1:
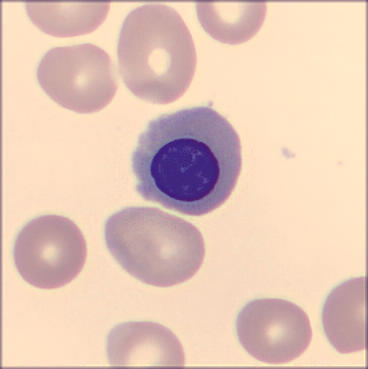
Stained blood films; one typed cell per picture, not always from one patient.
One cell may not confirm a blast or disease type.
Erythroblast.
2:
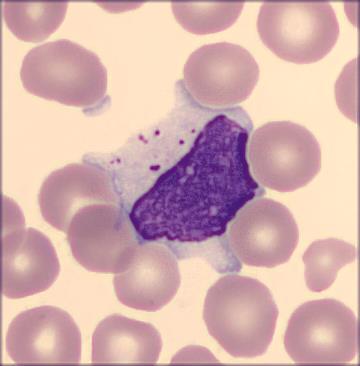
Large granular lymphocyte.
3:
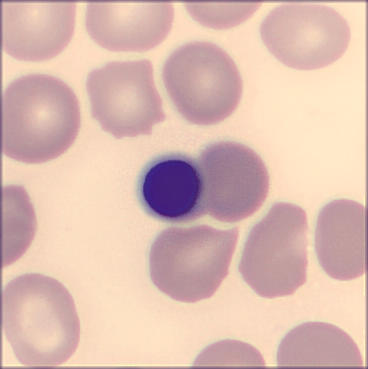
Erythroblast.
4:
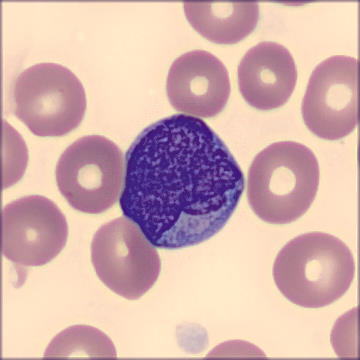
Acute promyelocytic leukemia (AML-M3) cell.
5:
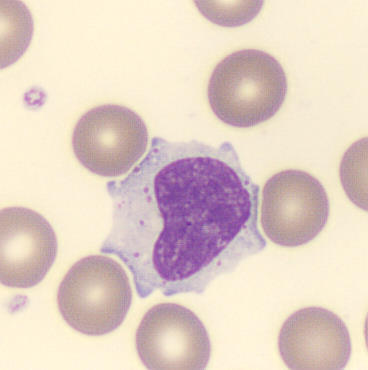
Large granular lymphocyte.
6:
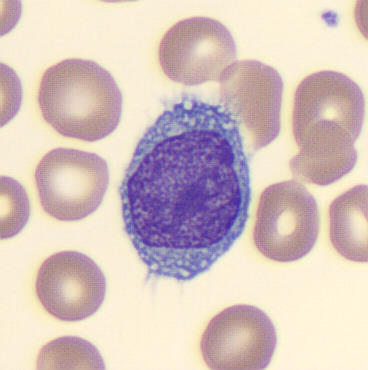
Hyperbasophilic/activated lymphocyte.
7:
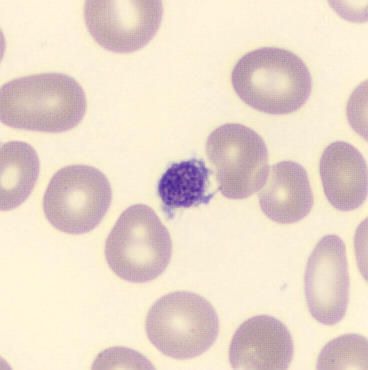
Giant platelet.
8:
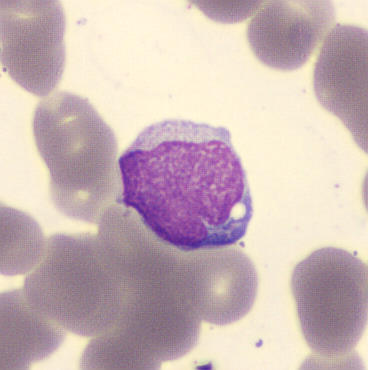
Monoblast.